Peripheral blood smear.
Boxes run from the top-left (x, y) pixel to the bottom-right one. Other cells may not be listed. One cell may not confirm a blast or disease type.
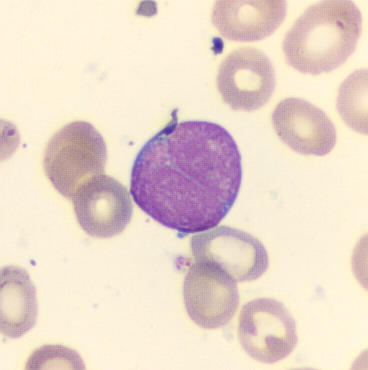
Lymphoblast: (129, 116) to (244, 235)